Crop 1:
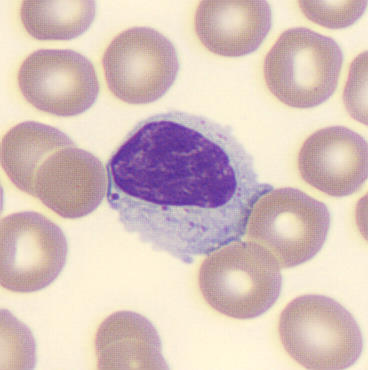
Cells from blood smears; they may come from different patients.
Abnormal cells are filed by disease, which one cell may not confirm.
Large granular lymphocyte.
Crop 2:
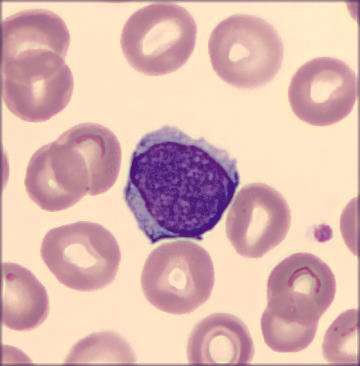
Lymphocyte.